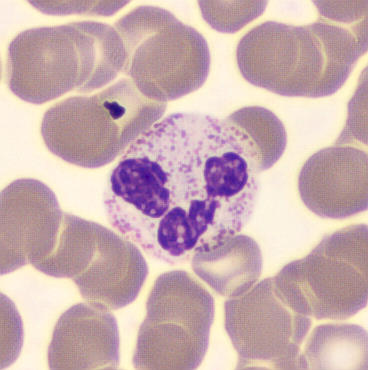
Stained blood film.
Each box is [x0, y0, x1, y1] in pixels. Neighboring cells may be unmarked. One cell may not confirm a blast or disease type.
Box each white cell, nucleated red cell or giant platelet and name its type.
Neutrophil: [100, 107, 260, 270]